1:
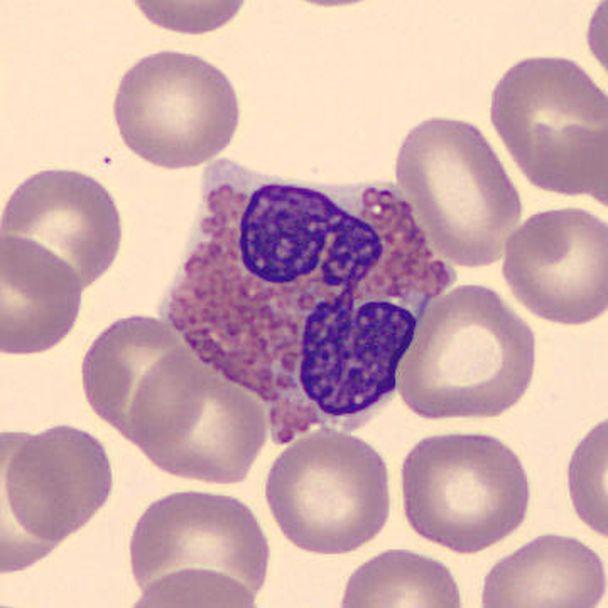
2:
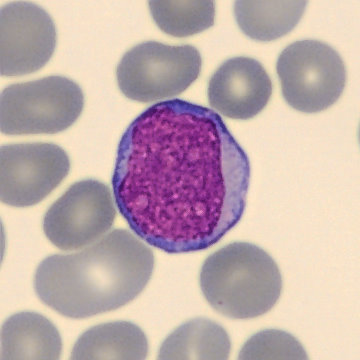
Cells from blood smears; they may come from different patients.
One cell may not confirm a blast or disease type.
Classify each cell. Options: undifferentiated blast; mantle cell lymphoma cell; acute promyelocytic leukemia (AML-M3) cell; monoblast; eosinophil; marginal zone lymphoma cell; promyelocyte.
1: eosinophil
2: undifferentiated blast